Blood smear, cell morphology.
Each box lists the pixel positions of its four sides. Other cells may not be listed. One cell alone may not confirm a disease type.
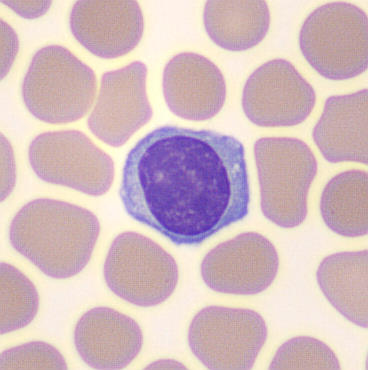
Chronic lymphocytic leukemia cell: left=118, top=122, right=254, bottom=249